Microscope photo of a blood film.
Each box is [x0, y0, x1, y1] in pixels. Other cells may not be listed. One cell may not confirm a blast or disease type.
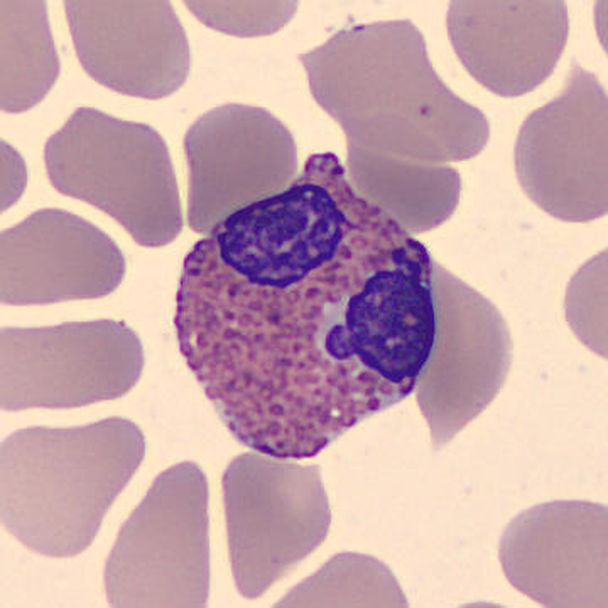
[170, 154, 439, 462]: eosinophil